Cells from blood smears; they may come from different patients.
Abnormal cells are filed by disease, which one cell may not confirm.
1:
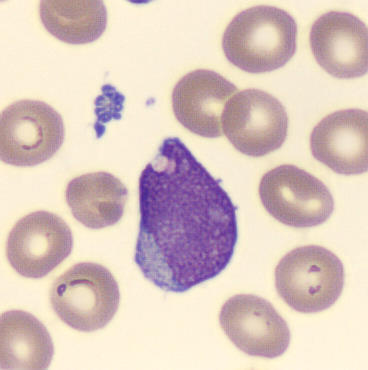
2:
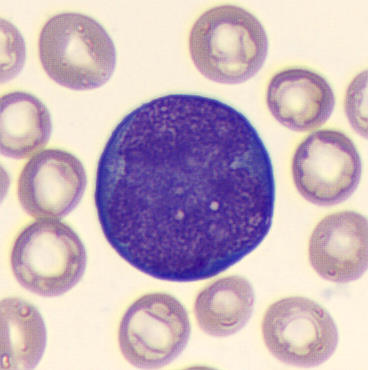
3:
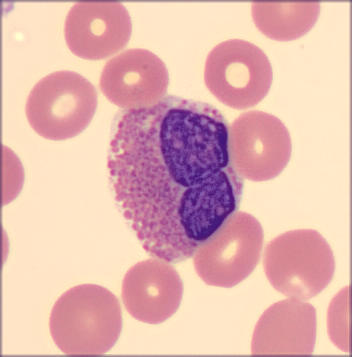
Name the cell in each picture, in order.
1: undifferentiated blast
2: acute promyelocytic leukemia (AML-M3) cell
3: eosinophil